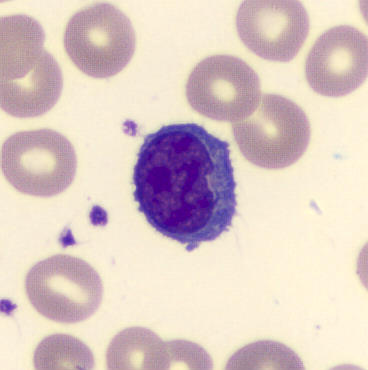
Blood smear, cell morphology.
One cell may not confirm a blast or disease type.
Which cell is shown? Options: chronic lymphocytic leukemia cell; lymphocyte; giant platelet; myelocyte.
This is a lymphocyte.